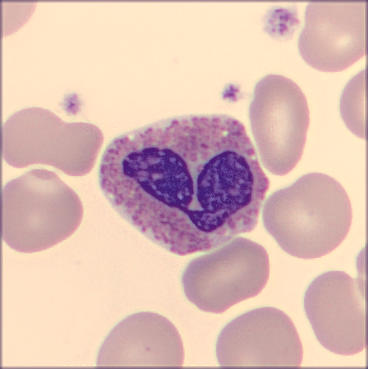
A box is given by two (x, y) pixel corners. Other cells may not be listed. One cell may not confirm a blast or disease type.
Peripheral blood smear.
(97, 112)-(266, 259): eosinophil